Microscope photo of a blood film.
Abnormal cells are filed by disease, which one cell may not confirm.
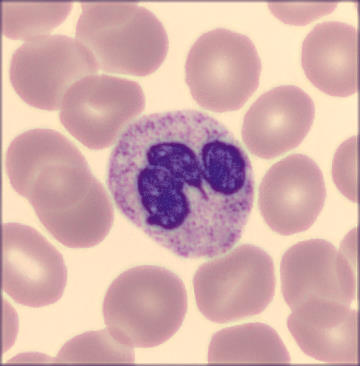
Neutrophil.